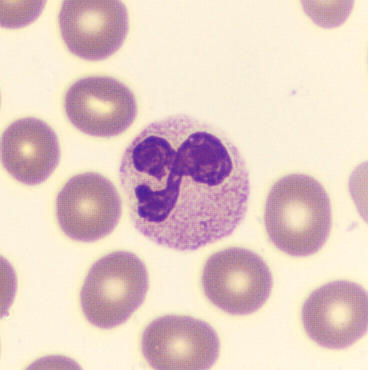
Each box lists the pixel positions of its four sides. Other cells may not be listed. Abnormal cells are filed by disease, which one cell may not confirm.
Blood smear, cell morphology.
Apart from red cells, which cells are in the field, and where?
Neutrophil: left=117, top=110, right=252, bottom=253